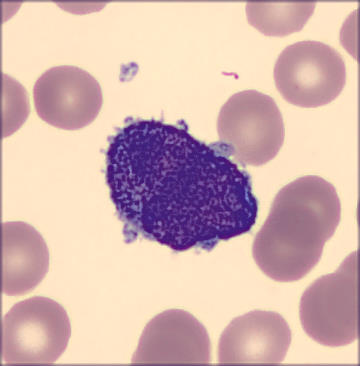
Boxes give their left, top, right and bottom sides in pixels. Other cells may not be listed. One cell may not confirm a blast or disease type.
Peripheral blood smear.
Acute promyelocytic leukemia (AML-M3) cell: left=101, top=116, right=257, bottom=256